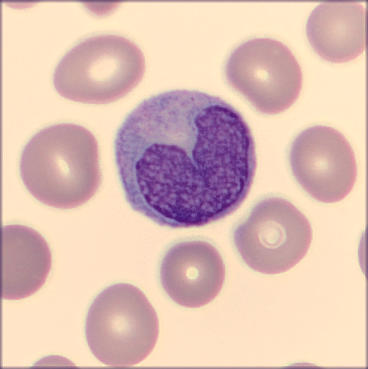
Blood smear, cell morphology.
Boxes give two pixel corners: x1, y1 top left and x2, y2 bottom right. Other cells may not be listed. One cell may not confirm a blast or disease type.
Monocyte: x1=112 y1=85 x2=258 y2=230